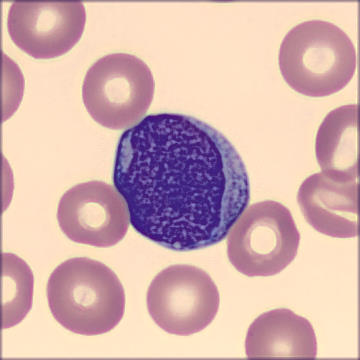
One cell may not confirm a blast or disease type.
Stained blood film.
Myeloblast.